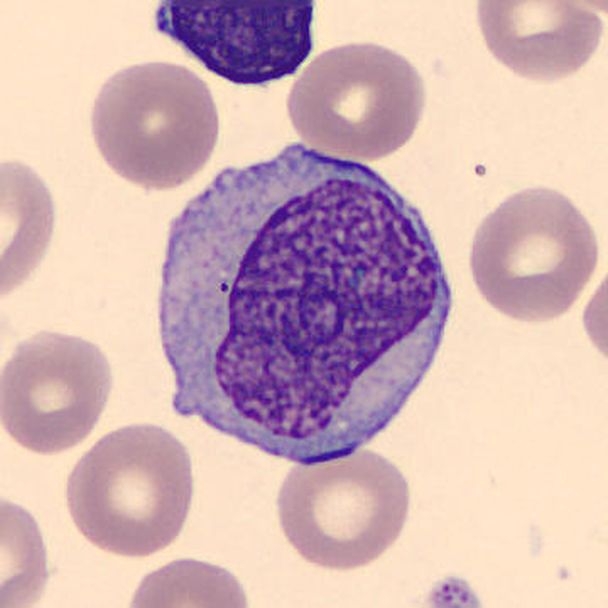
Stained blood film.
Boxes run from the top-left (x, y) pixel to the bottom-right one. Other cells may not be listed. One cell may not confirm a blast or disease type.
Monoblast: (156, 141) to (455, 462)